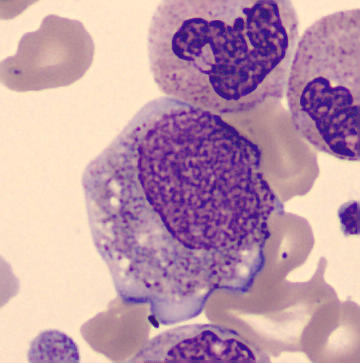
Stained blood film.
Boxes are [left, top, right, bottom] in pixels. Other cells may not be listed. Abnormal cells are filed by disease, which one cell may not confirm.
Monocyte: [80, 95, 294, 323]